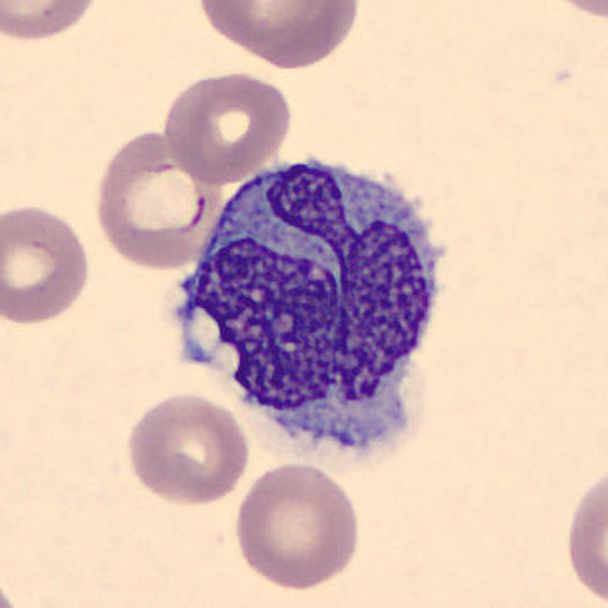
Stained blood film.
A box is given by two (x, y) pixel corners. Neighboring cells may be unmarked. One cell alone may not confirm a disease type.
Monocyte: (172, 157)-(443, 464)